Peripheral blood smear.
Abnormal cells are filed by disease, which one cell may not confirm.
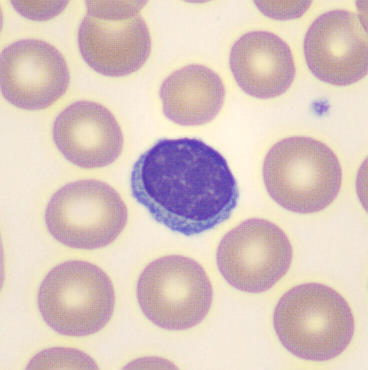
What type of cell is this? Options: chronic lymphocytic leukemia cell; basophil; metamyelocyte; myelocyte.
This is a chronic lymphocytic leukemia cell.